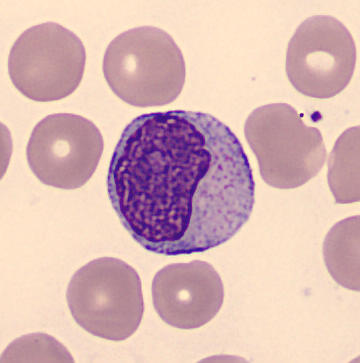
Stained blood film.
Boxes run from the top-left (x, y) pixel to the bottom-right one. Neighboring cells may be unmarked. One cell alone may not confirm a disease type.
(104, 108) to (256, 257): myelocyte